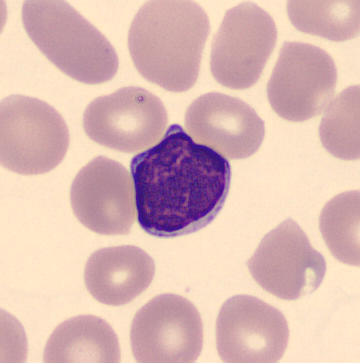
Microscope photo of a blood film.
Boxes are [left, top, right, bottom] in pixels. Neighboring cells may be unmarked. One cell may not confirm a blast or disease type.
Chronic lymphocytic leukemia cell: [128, 124, 231, 238]